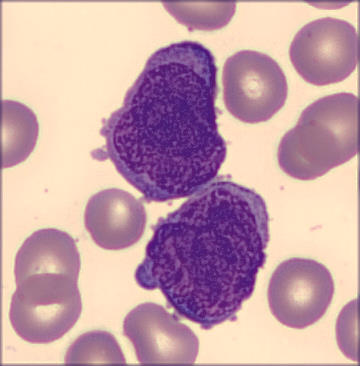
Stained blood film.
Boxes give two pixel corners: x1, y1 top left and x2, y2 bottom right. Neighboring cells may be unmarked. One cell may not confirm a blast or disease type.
x1=99 y1=42 x2=227 y2=203: acute promyelocytic leukemia (AML-M3) cell
x1=135 y1=178 x2=271 y2=328: acute promyelocytic leukemia (AML-M3) cell